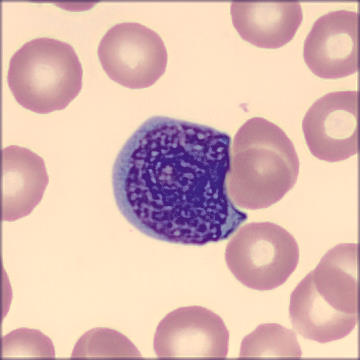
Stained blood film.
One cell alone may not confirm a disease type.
Classified as an undifferentiated blast.